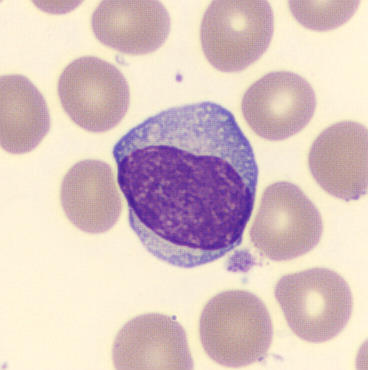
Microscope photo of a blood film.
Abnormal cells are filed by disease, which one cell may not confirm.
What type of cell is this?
Hyperbasophilic/activated lymphocyte.